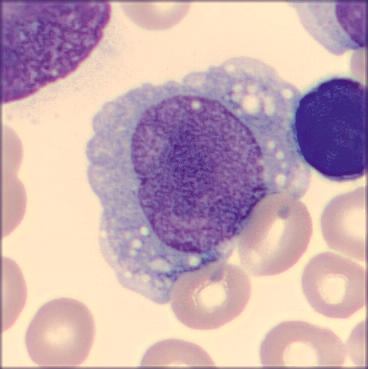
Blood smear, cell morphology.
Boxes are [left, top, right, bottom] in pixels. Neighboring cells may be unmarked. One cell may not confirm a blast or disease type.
[86, 58, 303, 304]: monoblast